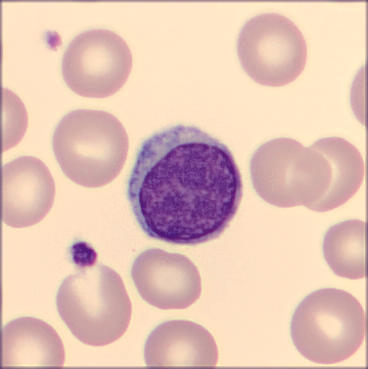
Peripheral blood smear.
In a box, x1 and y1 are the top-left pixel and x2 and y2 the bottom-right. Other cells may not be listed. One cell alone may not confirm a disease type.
Marginal zone lymphoma cell: x1=127 y1=122 x2=243 y2=245